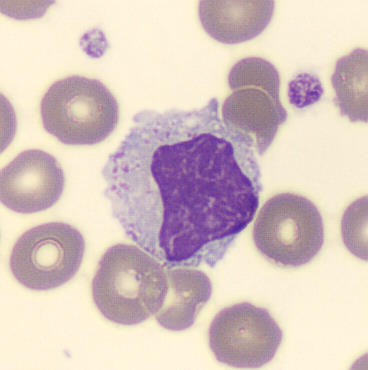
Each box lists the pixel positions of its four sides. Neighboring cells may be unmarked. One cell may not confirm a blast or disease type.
Peripheral blood smear.
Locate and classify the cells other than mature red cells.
Large granular lymphocyte: left=100, top=103, right=263, bottom=274